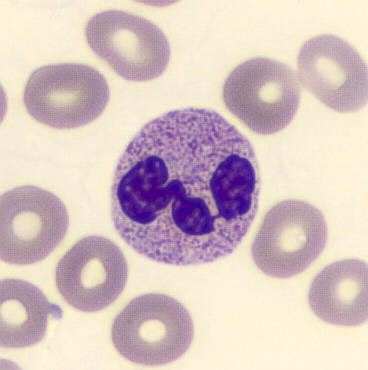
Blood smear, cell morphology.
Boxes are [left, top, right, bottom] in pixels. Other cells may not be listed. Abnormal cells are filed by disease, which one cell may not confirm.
[107, 106, 263, 270]: neutrophil